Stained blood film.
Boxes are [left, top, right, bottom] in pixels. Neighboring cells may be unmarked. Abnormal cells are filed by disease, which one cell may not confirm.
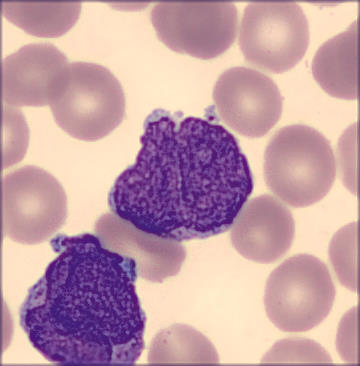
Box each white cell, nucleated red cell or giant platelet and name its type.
Acute promyelocytic leukemia (AML-M3) cell: [19, 233, 146, 365]
Acute promyelocytic leukemia (AML-M3) cell: [107, 106, 254, 242]